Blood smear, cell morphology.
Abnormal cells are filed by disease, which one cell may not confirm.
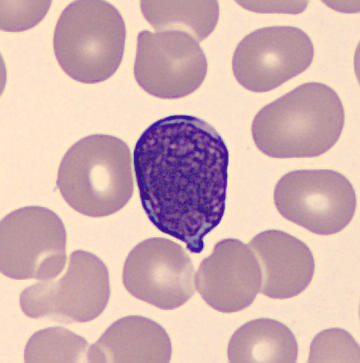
Lymphoblast.